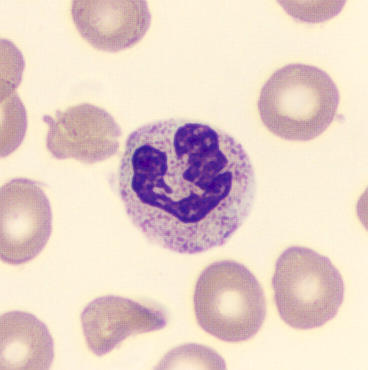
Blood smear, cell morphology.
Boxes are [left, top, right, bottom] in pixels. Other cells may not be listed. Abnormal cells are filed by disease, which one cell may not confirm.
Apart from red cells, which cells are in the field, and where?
Neutrophil: [115, 115, 258, 259]